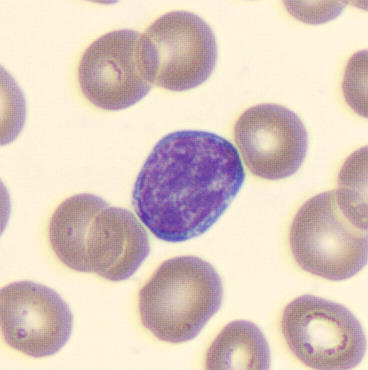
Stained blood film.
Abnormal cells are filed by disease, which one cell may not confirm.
The cell is a chronic lymphocytic leukemia cell.